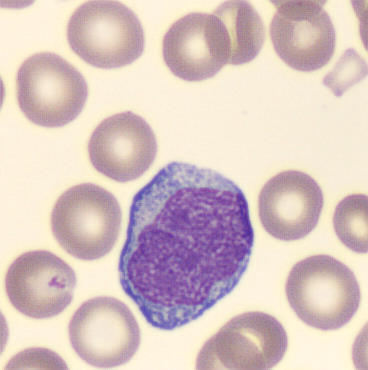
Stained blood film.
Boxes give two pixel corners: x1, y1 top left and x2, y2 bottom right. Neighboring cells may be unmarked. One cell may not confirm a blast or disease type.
x1=114 y1=158 x2=258 y2=332: hyperbasophilic/activated lymphocyte